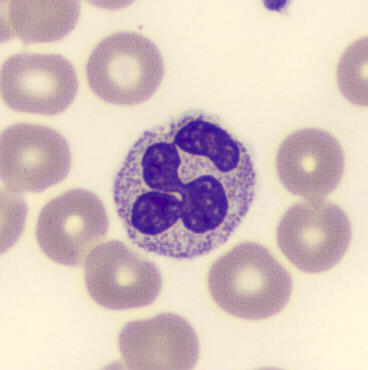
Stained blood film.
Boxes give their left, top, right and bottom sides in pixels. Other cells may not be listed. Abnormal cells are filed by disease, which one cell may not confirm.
left=112, top=107, right=258, bottom=260: neutrophil